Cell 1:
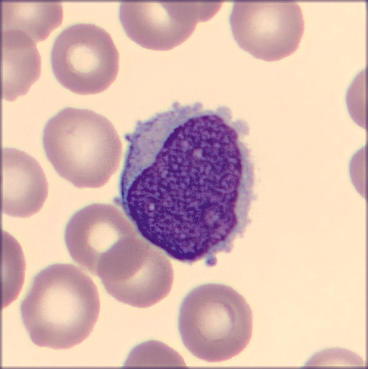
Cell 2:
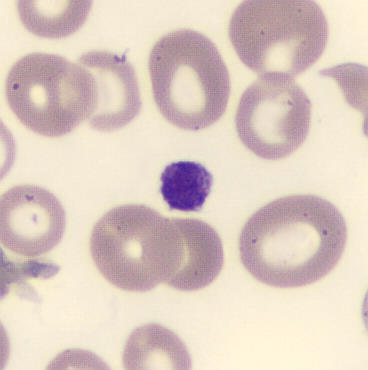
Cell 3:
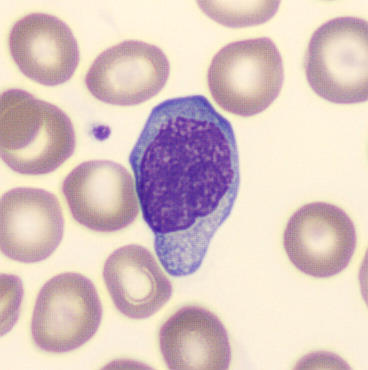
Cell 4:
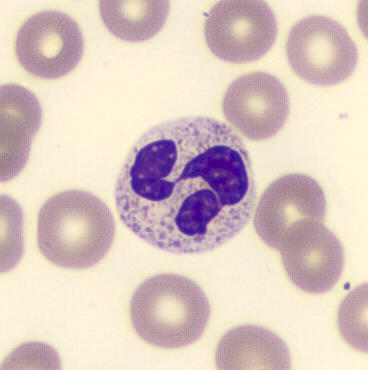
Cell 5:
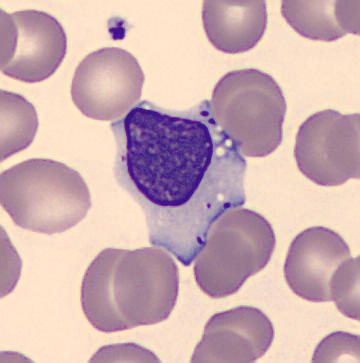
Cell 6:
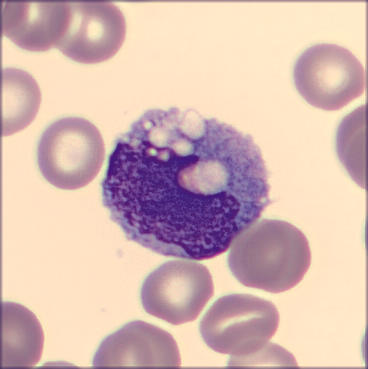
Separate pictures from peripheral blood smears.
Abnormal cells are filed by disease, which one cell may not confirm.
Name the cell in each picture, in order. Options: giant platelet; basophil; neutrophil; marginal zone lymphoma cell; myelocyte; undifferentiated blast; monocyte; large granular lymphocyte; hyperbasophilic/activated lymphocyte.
Cell 1: undifferentiated blast
Cell 2: giant platelet
Cell 3: hyperbasophilic/activated lymphocyte
Cell 4: neutrophil
Cell 5: large granular lymphocyte
Cell 6: monocyte